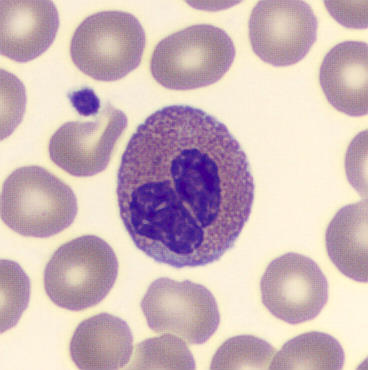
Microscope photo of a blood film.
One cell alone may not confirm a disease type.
This is an eosinophil.